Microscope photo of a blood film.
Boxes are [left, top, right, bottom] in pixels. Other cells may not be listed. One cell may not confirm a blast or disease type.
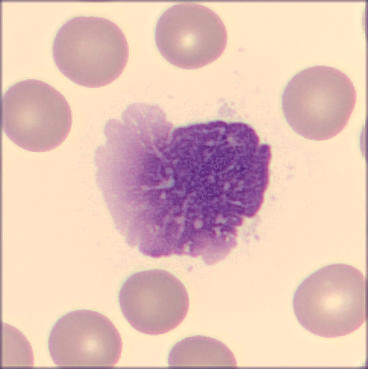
[94, 106, 270, 265]: lysed cell